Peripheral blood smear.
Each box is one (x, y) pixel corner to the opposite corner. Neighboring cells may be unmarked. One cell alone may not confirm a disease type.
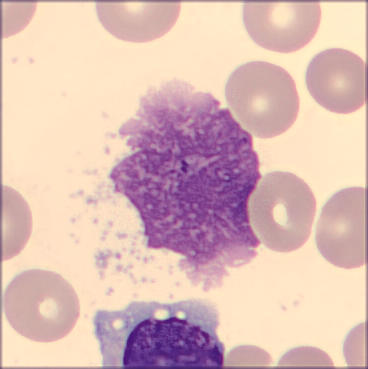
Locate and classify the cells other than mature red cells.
Chronic lymphocytic leukemia cell: (80, 309) to (245, 369)
Lysed cell: (109, 82) to (261, 290)